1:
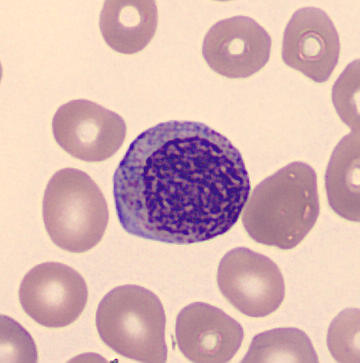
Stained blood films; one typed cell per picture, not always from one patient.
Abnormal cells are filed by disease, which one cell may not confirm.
Myelocyte.
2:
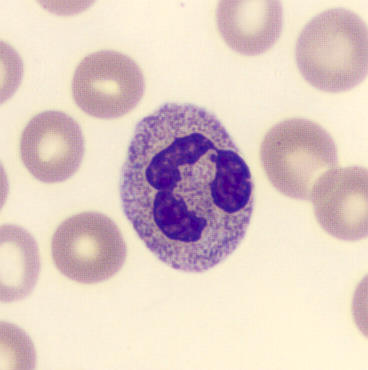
Neutrophil.
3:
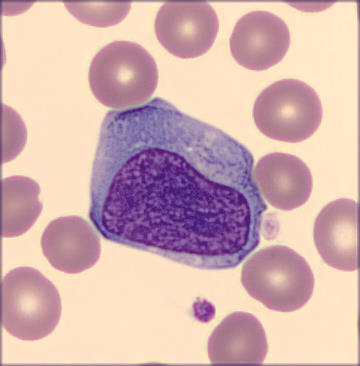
Hyperbasophilic/activated lymphocyte.
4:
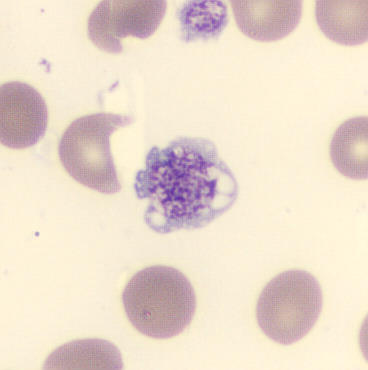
Giant platelet.